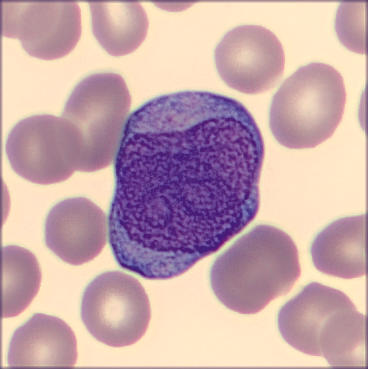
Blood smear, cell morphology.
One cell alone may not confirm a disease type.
Classified as a myeloblast.